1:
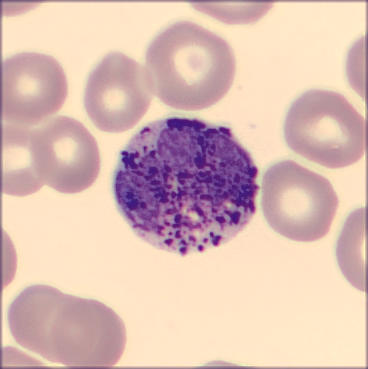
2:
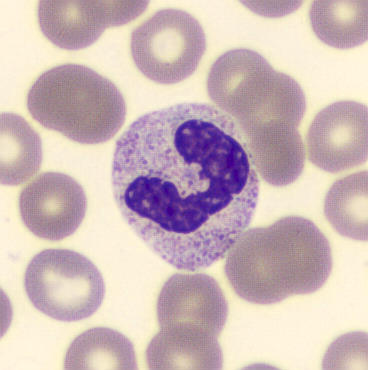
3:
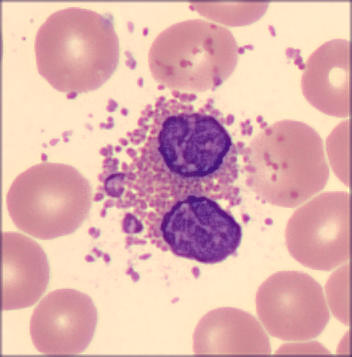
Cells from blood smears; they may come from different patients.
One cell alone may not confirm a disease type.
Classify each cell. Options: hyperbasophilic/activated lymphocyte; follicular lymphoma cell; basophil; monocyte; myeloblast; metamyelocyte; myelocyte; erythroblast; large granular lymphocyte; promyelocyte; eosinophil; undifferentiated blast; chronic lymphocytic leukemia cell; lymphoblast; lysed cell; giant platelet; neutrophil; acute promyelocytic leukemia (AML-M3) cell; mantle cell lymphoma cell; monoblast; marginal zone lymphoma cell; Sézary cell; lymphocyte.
1: basophil
2: neutrophil
3: eosinophil